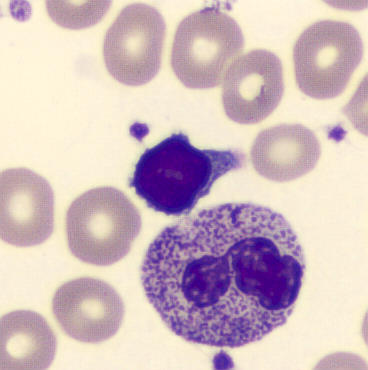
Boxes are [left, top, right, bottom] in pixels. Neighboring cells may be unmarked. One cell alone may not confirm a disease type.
Peripheral blood smear.
Lymphocyte: [128, 130, 238, 214]
Neutrophil: [137, 198, 307, 350]